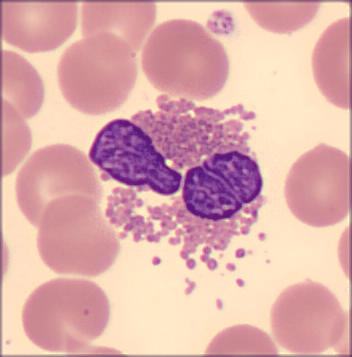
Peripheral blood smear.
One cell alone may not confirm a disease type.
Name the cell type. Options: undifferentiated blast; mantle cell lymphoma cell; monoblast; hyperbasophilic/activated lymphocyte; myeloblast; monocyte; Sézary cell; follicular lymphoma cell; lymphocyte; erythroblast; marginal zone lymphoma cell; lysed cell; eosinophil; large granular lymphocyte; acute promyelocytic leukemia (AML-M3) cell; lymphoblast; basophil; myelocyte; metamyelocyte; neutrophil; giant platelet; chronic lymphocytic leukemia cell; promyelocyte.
Eosinophil.